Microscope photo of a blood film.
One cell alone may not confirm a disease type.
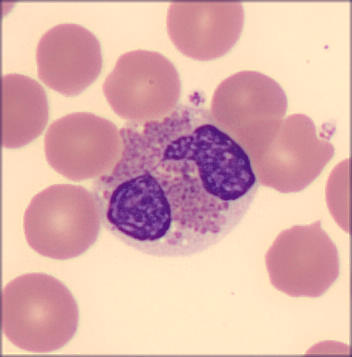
The cell is an eosinophil.